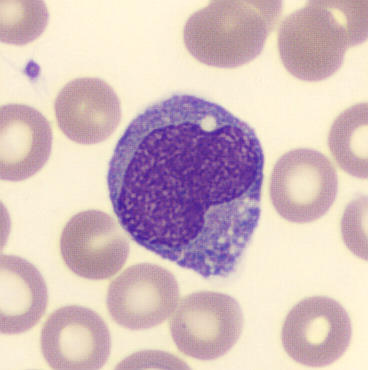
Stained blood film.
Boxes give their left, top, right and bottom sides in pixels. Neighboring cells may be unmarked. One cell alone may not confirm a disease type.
Monocyte: left=104, top=89, right=268, bottom=280